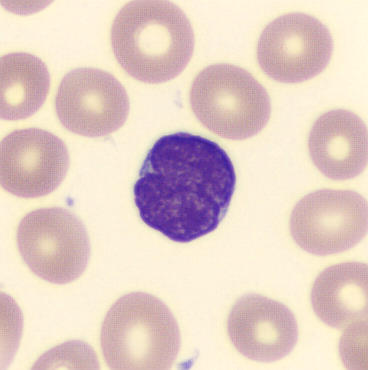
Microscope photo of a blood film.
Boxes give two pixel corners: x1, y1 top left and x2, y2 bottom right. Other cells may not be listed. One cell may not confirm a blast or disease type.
Mantle cell lymphoma cell: x1=131 y1=127 x2=239 y2=243